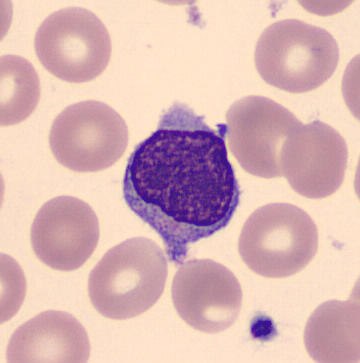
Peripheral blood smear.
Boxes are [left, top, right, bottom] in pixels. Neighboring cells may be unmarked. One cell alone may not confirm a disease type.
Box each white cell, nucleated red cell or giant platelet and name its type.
Hyperbasophilic/activated lymphocyte: [120, 104, 241, 260]